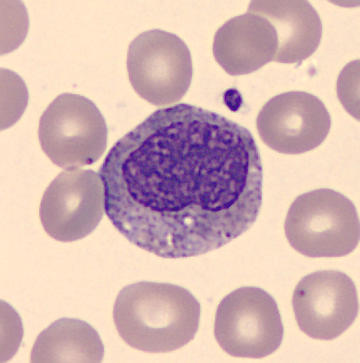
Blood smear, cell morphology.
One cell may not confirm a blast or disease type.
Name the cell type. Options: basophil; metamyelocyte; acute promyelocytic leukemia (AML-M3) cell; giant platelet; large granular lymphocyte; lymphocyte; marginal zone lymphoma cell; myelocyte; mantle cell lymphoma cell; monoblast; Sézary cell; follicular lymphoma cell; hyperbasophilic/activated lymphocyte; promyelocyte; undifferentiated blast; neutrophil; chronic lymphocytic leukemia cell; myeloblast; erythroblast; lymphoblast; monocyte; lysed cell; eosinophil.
Myelocyte.